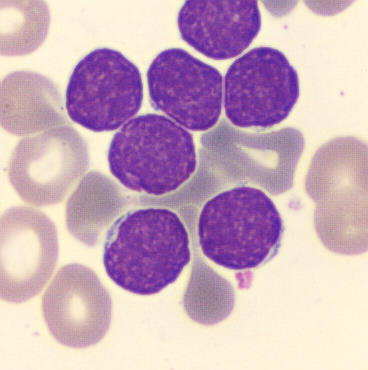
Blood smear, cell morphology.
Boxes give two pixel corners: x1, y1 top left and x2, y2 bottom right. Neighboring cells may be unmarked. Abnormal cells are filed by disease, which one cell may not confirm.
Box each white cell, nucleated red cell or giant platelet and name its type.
7 cells are marked: follicular lymphoma cell (7).
Follicular lymphoma cell: x1=60 y1=36 x2=125 y2=103
Follicular lymphoma cell: x1=96 y1=197 x2=190 y2=288
Follicular lymphoma cell: x1=118 y1=116 x2=195 y2=183
Follicular lymphoma cell: x1=144 y1=41 x2=219 y2=113
Follicular lymphoma cell: x1=159 y1=0 x2=261 y2=38
Follicular lymphoma cell: x1=197 y1=185 x2=286 y2=271
Follicular lymphoma cell: x1=222 y1=44 x2=303 y2=129